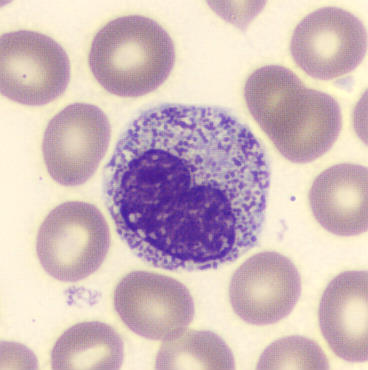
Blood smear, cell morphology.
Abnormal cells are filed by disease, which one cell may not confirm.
Metamyelocyte.